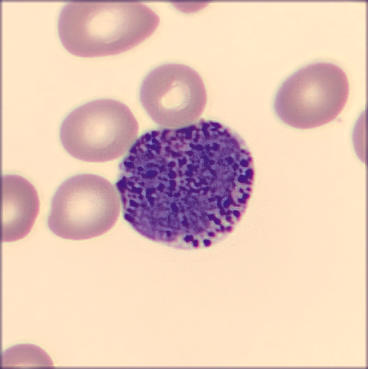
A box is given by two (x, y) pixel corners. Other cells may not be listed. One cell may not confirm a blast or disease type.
Blood smear, cell morphology.
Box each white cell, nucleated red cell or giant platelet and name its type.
Basophil: (115, 117)-(255, 251)